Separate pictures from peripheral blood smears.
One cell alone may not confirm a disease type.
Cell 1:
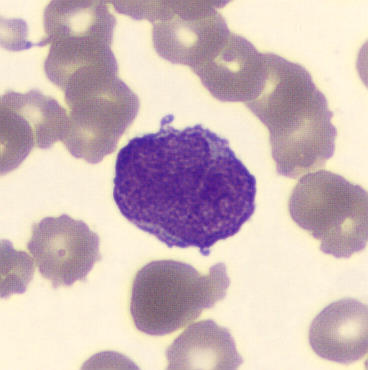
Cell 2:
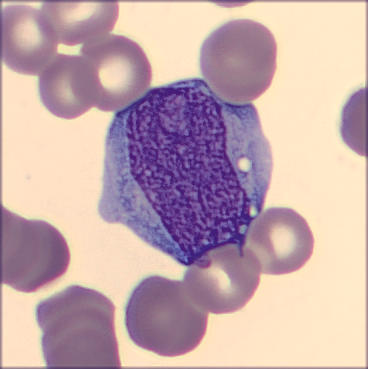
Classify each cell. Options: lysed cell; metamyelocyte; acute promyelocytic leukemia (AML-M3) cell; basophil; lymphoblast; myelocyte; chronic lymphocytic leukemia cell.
Cell 1: acute promyelocytic leukemia (AML-M3) cell
Cell 2: lymphoblast